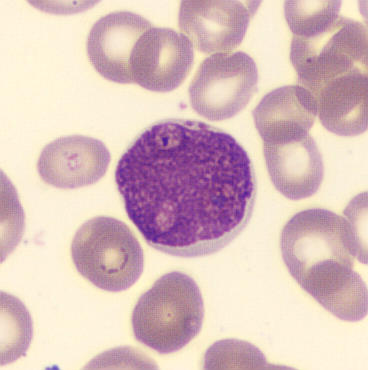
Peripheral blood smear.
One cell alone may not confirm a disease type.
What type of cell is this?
Lymphoblast.